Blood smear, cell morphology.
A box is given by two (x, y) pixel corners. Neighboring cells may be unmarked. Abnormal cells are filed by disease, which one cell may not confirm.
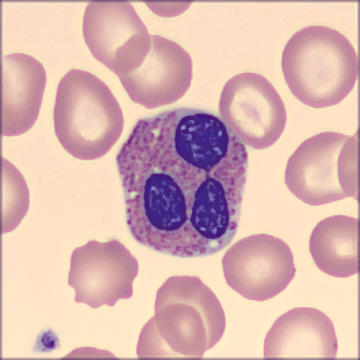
(116, 105)-(251, 260): eosinophil